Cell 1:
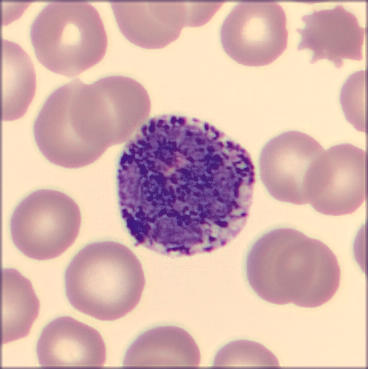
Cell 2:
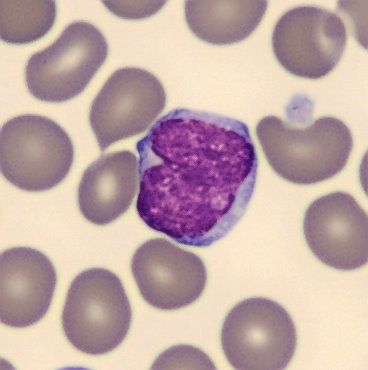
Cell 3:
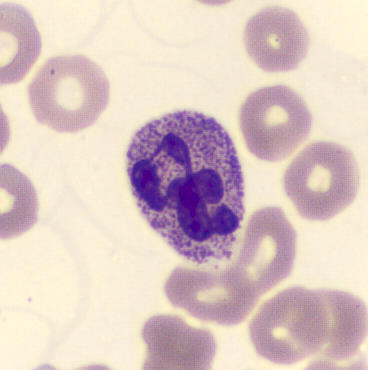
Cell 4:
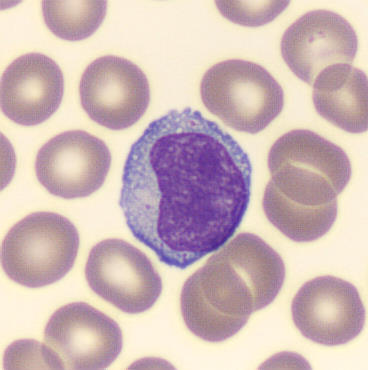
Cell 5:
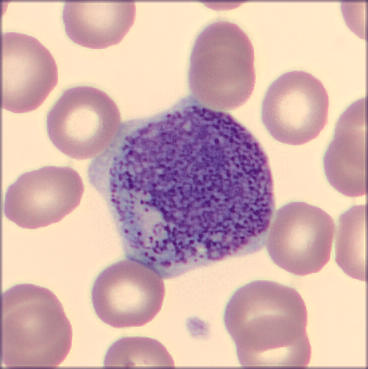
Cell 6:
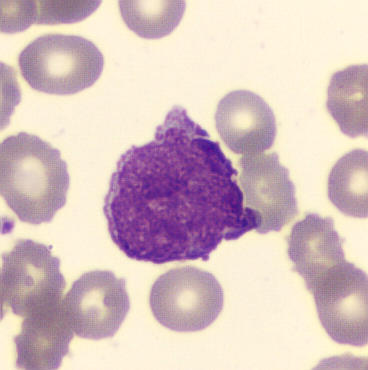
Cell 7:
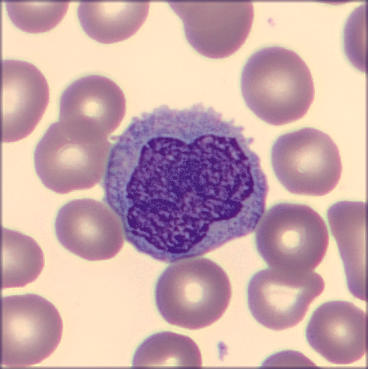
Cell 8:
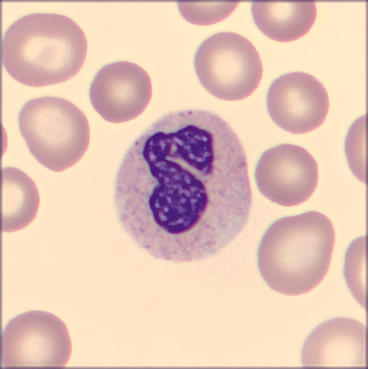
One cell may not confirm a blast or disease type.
Cells from blood smears; they may come from different patients.
Cell 1: basophil
Cell 2: follicular lymphoma cell
Cell 3: neutrophil
Cell 4: hyperbasophilic/activated lymphocyte
Cell 5: myelocyte
Cell 6: acute promyelocytic leukemia (AML-M3) cell
Cell 7: monocyte
Cell 8: neutrophil